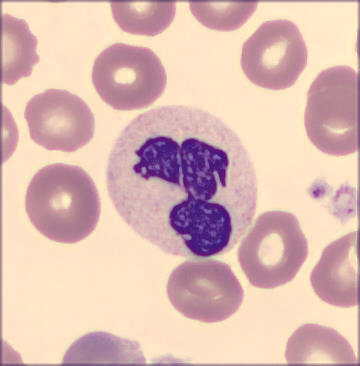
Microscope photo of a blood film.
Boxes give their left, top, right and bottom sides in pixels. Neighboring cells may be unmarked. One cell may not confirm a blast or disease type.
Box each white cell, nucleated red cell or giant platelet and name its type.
Neutrophil: left=105, top=103, right=257, bottom=257